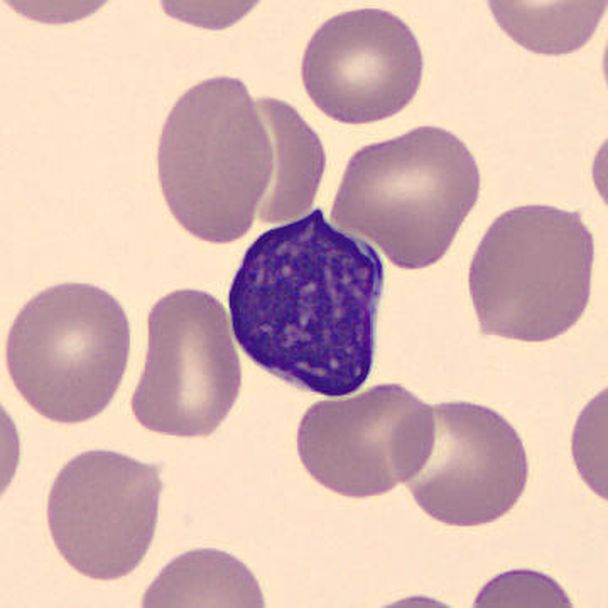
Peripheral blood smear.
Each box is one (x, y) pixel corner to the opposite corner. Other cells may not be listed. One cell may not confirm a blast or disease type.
Chronic lymphocytic leukemia cell: (227, 207) to (385, 397)